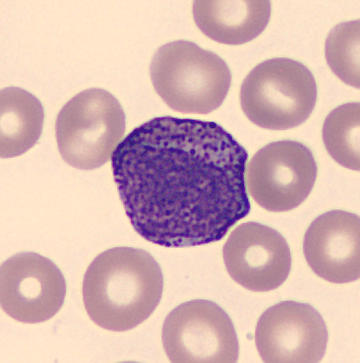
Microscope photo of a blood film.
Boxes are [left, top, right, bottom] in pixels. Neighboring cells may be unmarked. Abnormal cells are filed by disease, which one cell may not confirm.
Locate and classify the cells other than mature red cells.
Promyelocyte: [109, 114, 251, 250]